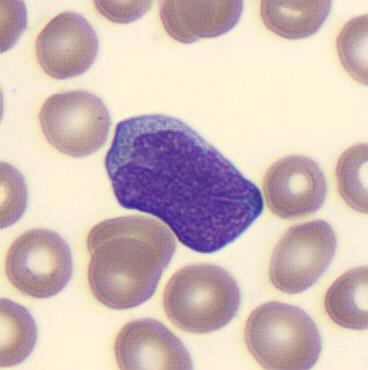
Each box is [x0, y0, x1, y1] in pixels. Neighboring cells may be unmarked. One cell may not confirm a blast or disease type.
Peripheral blood smear.
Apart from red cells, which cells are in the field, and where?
Myeloblast: [101, 106, 263, 254]